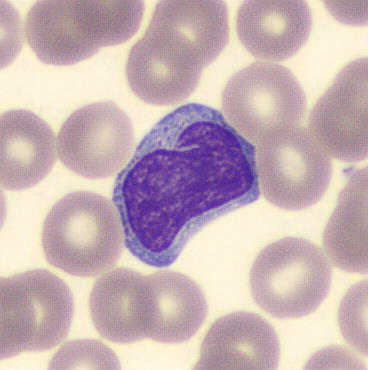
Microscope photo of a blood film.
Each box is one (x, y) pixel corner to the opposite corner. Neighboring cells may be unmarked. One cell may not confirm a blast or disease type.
(112, 102) to (261, 268): hyperbasophilic/activated lymphocyte